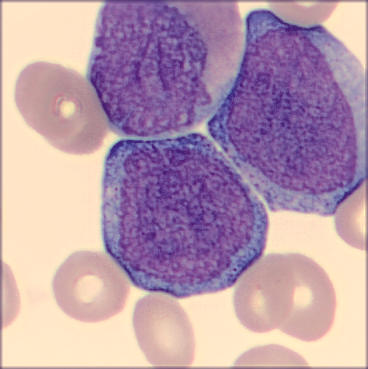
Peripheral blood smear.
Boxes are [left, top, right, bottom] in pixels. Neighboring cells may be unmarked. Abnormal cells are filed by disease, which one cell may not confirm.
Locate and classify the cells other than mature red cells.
Monoblast: [85, 1, 242, 140]
Monoblast: [96, 130, 267, 298]
Monoblast: [206, 10, 364, 217]
3 cells are marked: monoblast (3).